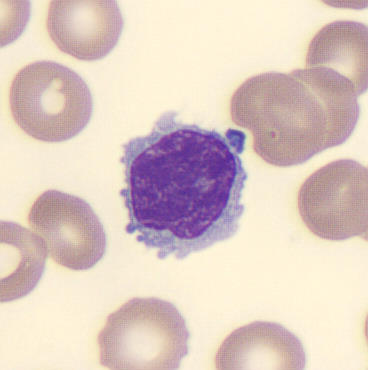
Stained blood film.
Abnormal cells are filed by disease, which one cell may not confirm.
This is a marginal zone lymphoma cell.